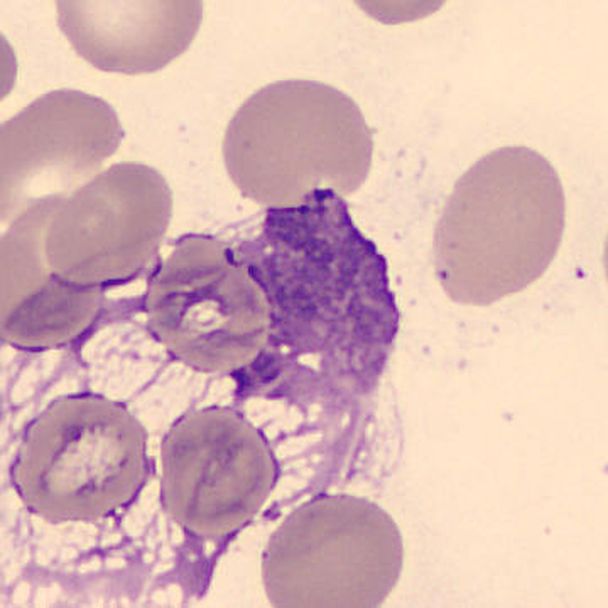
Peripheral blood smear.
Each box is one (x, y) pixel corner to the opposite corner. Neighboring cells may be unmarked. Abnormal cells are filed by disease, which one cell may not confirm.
Lysed cell: (13, 190) to (400, 602)